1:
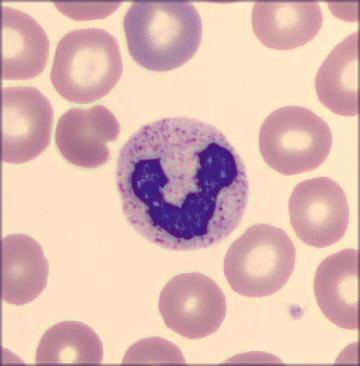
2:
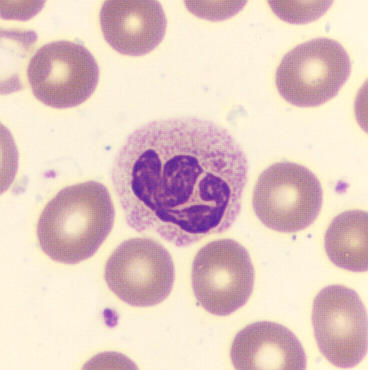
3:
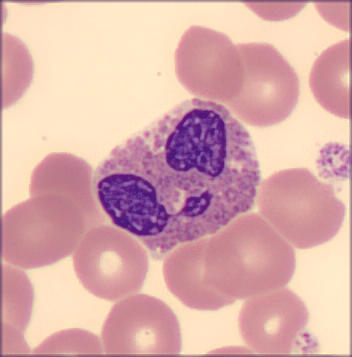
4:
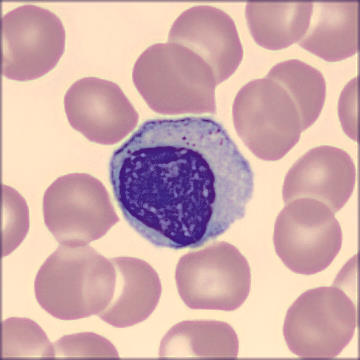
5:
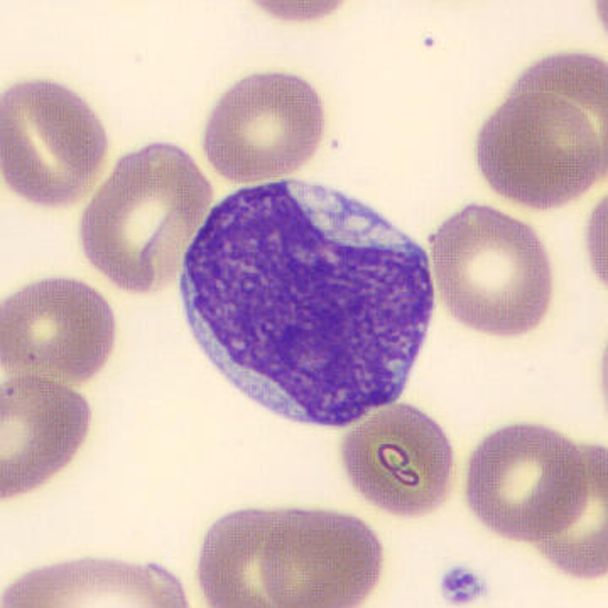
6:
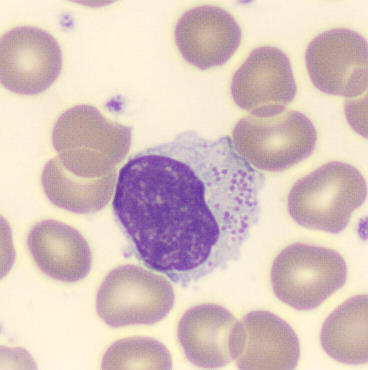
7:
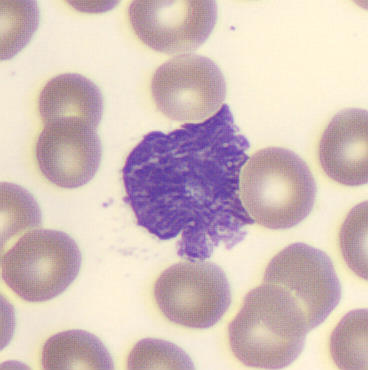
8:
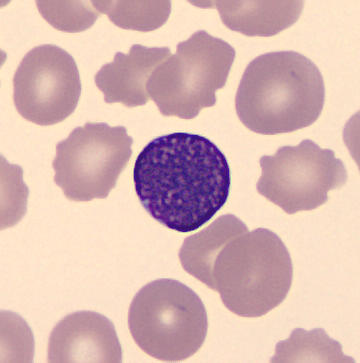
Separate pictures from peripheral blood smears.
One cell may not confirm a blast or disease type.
1: neutrophil
2: neutrophil
3: eosinophil
4: large granular lymphocyte
5: myeloblast
6: large granular lymphocyte
7: lysed cell
8: follicular lymphoma cell